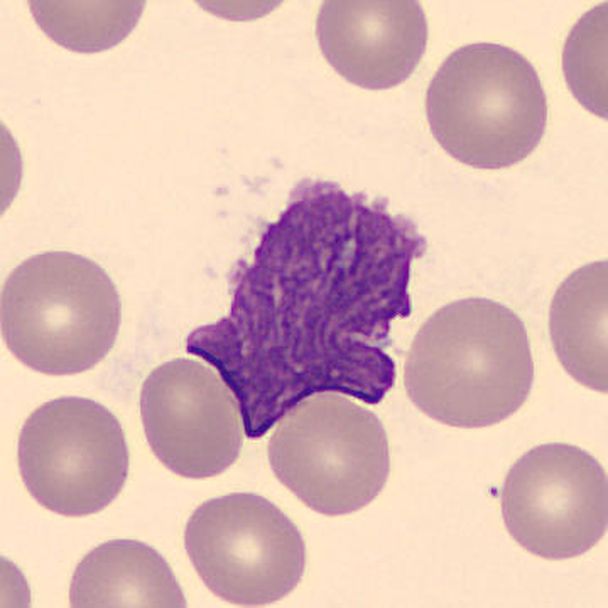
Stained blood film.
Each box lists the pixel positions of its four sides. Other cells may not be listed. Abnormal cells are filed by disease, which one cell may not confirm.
Lysed cell: left=188, top=176, right=424, bottom=438